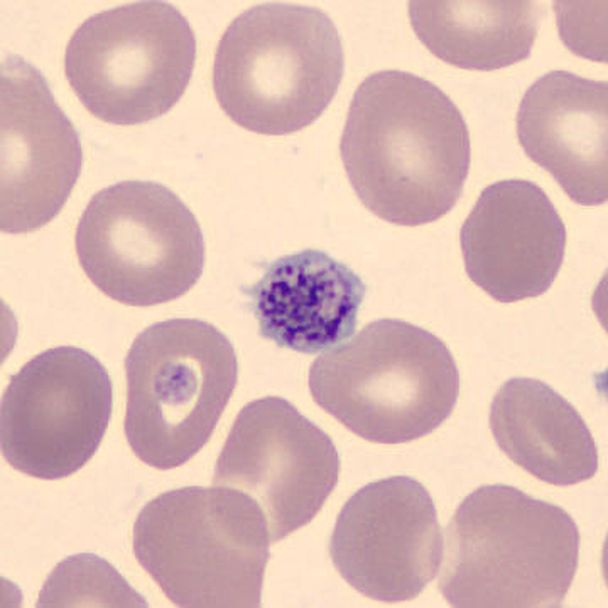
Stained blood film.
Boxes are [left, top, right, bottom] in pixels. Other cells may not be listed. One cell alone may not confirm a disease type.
Giant platelet: [250, 232, 366, 352]